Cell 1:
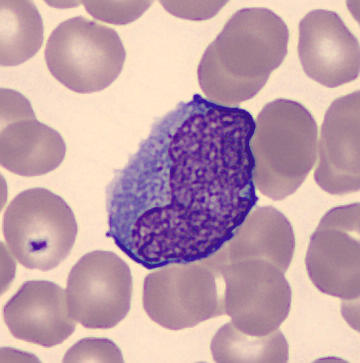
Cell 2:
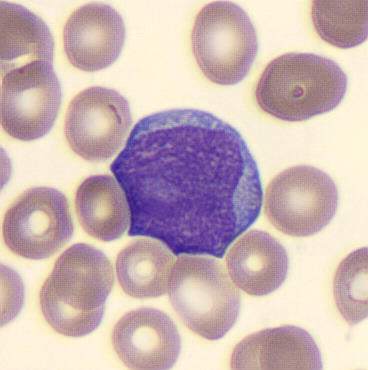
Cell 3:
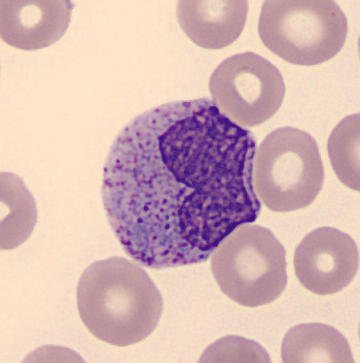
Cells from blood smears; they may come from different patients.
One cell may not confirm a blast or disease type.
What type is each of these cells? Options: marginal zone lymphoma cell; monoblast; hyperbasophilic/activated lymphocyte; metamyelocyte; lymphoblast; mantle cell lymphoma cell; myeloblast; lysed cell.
Cell 1: hyperbasophilic/activated lymphocyte
Cell 2: myeloblast
Cell 3: metamyelocyte